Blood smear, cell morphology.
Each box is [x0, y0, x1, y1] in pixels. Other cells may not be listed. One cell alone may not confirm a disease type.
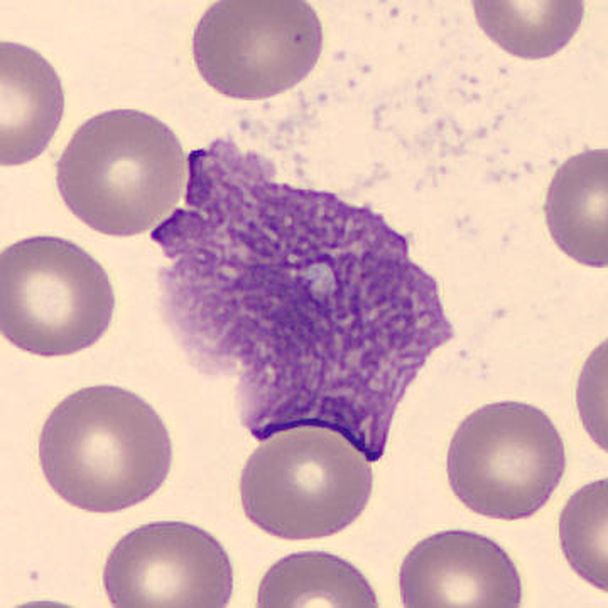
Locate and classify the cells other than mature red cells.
Lysed cell: [149, 141, 446, 462]